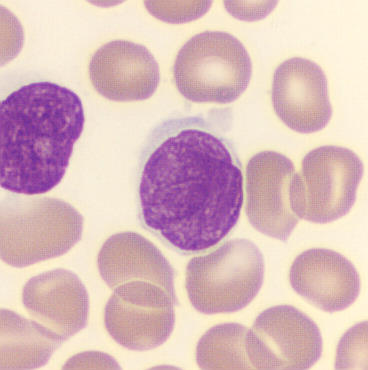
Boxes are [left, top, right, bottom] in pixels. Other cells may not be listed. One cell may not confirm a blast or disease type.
Microscope photo of a blood film.
Sézary cell: [132, 113, 246, 254]